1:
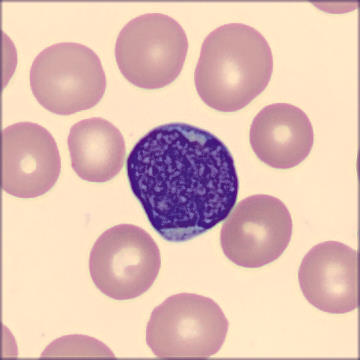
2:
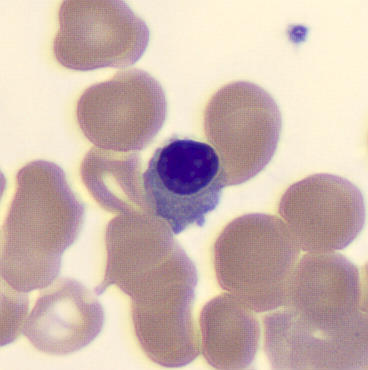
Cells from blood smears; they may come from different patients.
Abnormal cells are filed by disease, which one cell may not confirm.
1: undifferentiated blast
2: erythroblast